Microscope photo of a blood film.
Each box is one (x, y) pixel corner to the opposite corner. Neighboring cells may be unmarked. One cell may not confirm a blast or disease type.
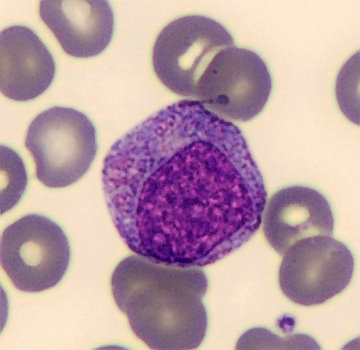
Promyelocyte: (97, 98) to (269, 268)